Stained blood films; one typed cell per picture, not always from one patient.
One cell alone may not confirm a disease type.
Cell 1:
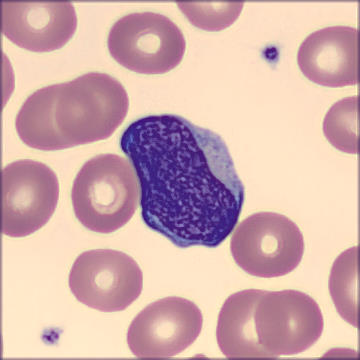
Undifferentiated blast.
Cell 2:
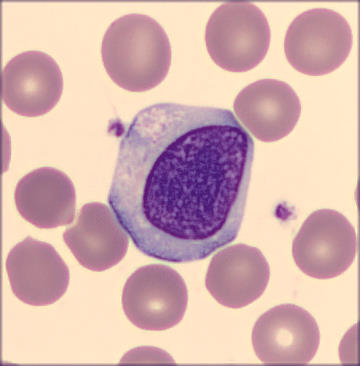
Hyperbasophilic/activated lymphocyte.
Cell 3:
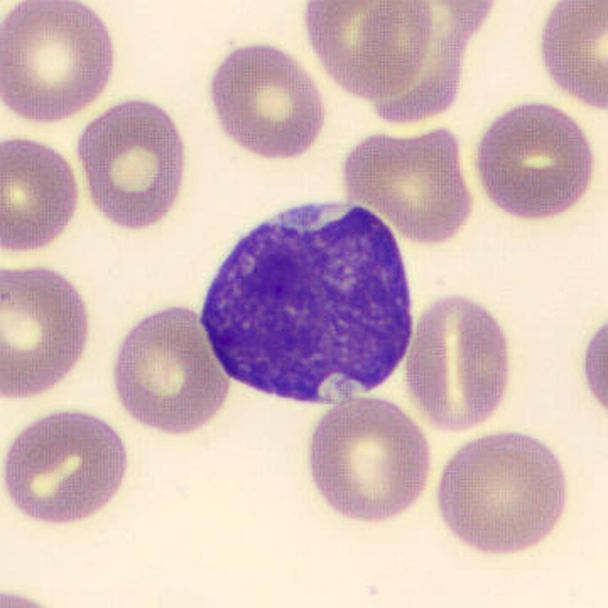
Undifferentiated blast.